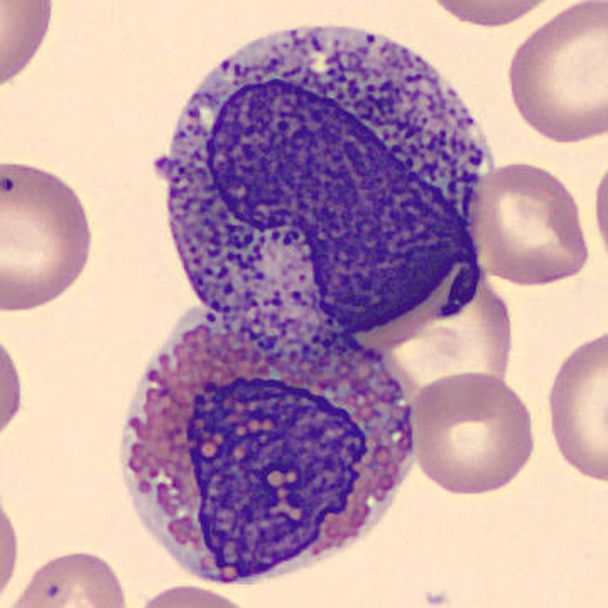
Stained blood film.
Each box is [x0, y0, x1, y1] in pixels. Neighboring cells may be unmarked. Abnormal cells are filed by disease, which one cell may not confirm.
Eosinophil: [135, 352, 391, 556]
Promyelocyte: [160, 22, 488, 354]